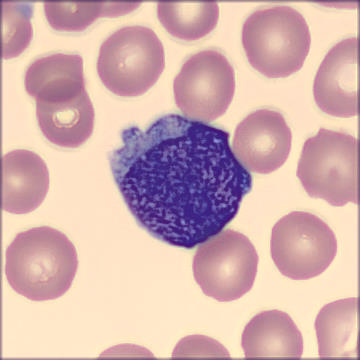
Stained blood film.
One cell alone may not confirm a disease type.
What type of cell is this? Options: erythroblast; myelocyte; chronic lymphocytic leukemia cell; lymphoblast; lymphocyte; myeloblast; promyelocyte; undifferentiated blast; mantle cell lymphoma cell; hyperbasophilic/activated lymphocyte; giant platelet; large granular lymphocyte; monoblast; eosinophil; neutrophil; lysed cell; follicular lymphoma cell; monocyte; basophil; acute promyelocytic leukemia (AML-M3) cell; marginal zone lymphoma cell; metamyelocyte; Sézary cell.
The cell is a lymphoblast.